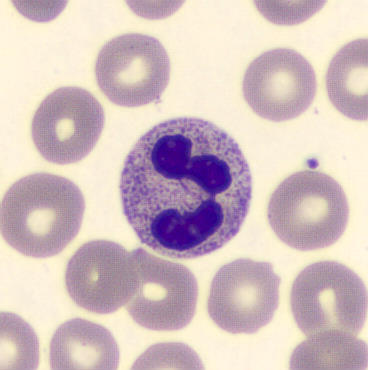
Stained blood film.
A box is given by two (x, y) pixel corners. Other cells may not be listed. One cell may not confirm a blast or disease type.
(115, 115)-(256, 262): neutrophil